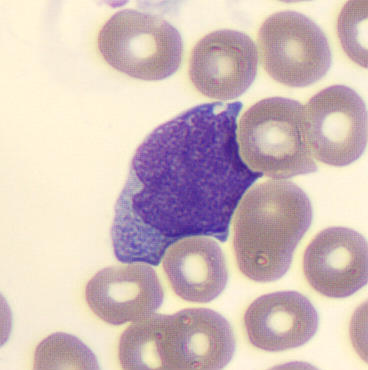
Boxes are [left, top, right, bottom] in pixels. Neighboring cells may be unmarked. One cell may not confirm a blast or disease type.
Blood smear, cell morphology.
Myeloblast: [106, 96, 258, 270]